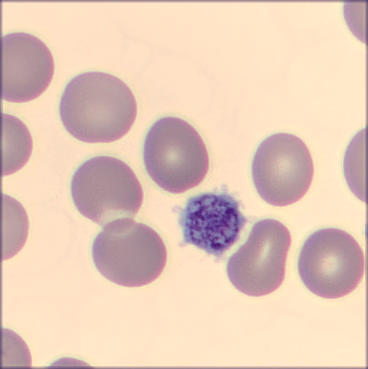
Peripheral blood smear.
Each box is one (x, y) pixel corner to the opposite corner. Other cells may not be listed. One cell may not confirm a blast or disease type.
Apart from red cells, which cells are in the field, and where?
Giant platelet: (177, 193) to (245, 256)